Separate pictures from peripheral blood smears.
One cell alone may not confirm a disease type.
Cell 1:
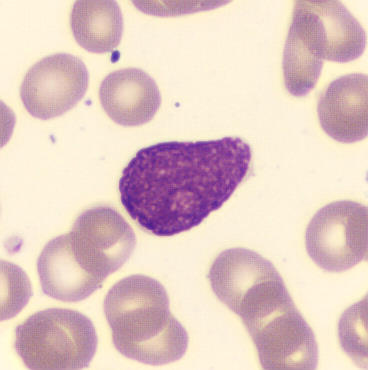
Lymphoblast.
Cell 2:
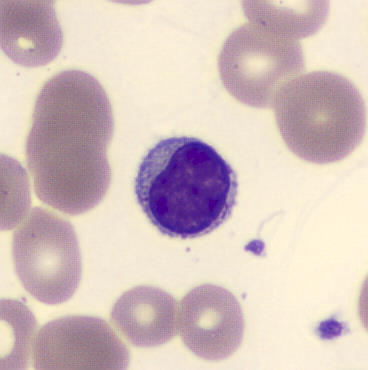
Lymphocyte.
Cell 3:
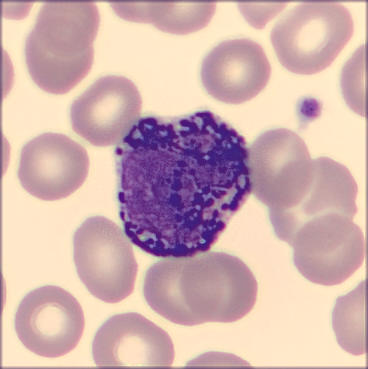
Basophil.
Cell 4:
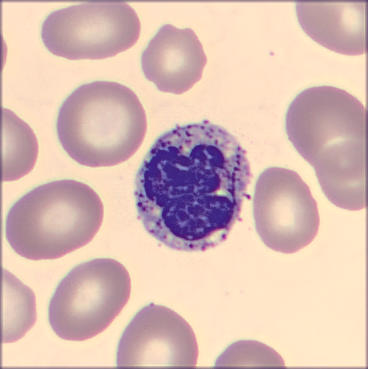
Basophil.